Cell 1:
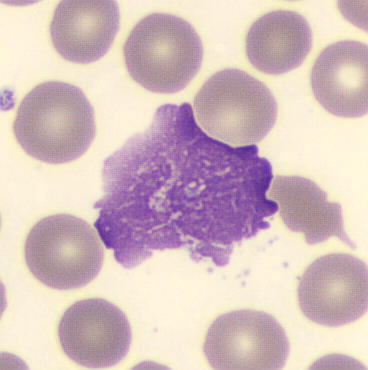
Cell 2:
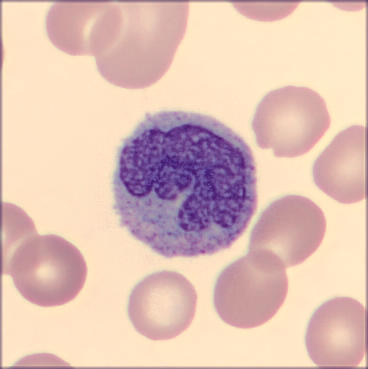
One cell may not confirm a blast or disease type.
Separate pictures from peripheral blood smears.
Cell 1: lysed cell
Cell 2: monocyte